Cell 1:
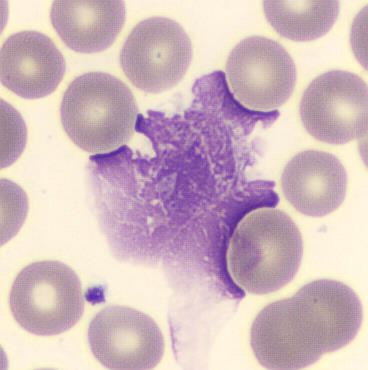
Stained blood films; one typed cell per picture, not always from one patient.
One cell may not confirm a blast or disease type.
Lysed cell.
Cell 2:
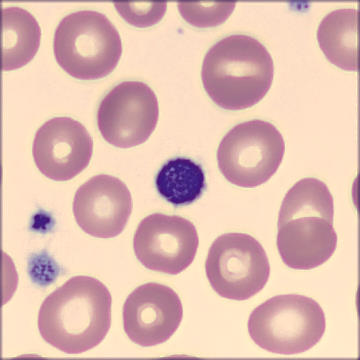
Giant platelet.
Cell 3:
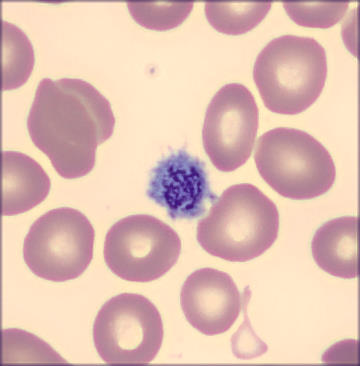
Giant platelet.
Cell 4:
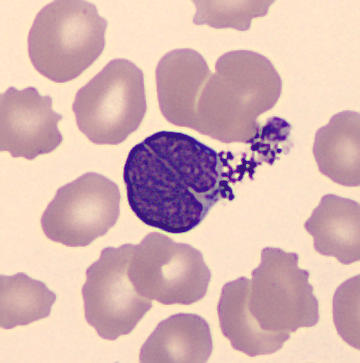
Follicular lymphoma cell.